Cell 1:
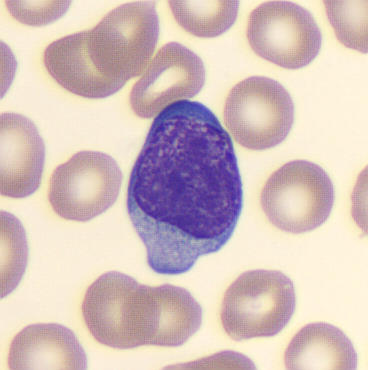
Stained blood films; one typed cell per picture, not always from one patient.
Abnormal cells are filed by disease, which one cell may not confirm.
Mantle cell lymphoma cell.
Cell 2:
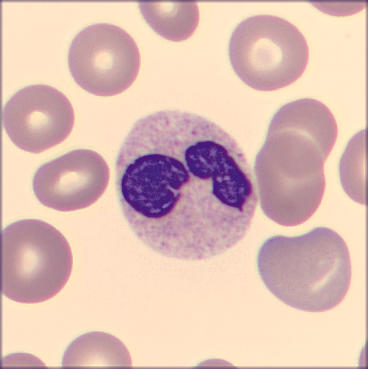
Neutrophil.
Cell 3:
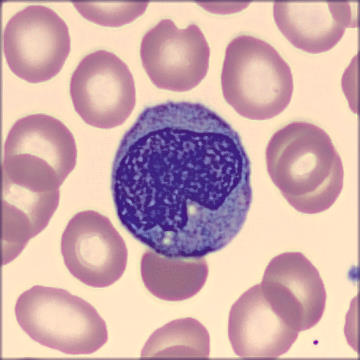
Monocyte.
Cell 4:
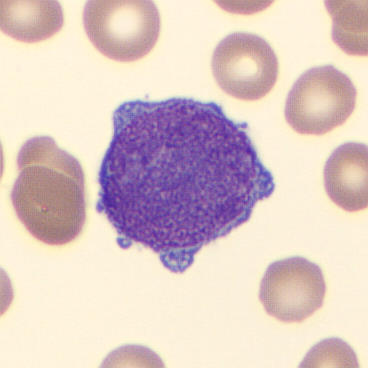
Acute promyelocytic leukemia (AML-M3) cell.